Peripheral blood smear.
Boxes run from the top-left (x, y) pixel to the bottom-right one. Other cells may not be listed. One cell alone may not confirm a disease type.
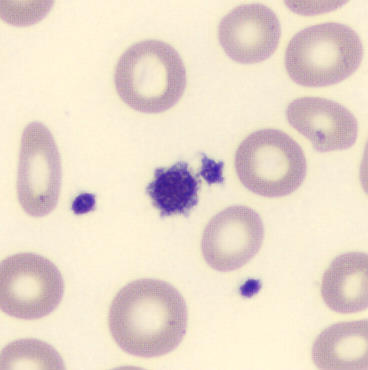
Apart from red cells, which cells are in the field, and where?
Giant platelet: (144, 161) to (203, 218)